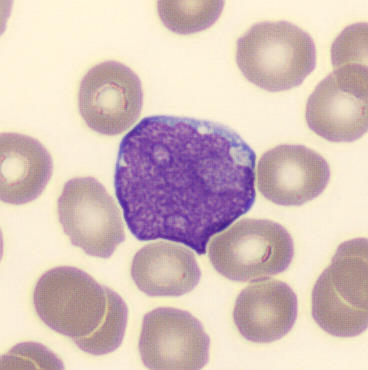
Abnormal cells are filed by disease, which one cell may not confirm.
Peripheral blood smear.
Classified as a myeloblast.